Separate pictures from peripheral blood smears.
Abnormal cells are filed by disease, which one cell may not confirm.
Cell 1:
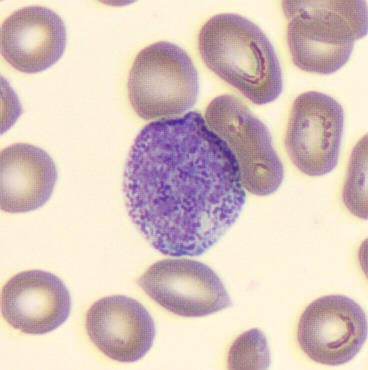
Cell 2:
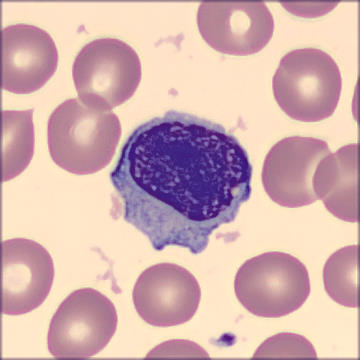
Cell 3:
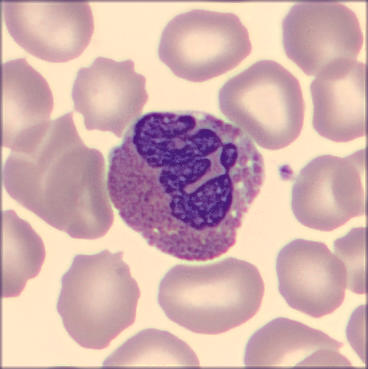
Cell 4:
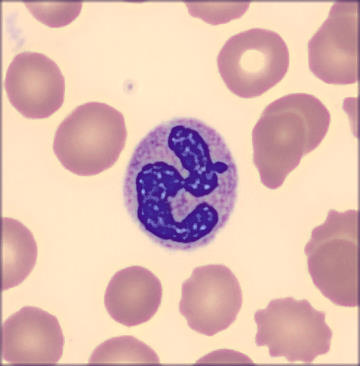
Cell 1: myelocyte
Cell 2: chronic lymphocytic leukemia cell
Cell 3: eosinophil
Cell 4: neutrophil